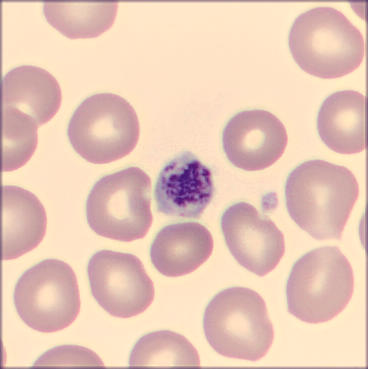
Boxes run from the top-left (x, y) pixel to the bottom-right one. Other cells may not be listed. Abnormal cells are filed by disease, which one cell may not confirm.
Blood smear, cell morphology.
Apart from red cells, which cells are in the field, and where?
Giant platelet: (152, 152) to (216, 219)